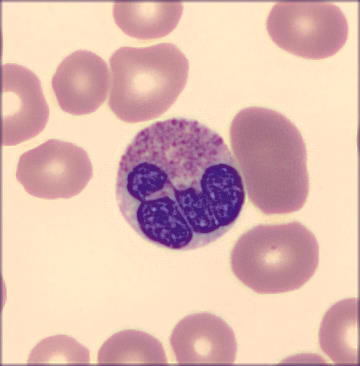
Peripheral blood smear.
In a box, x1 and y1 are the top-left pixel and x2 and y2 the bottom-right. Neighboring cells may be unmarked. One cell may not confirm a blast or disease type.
Eosinophil: x1=113 y1=116 x2=246 y2=252